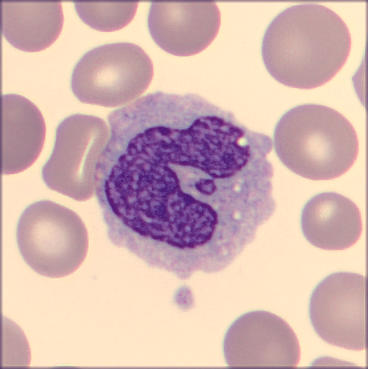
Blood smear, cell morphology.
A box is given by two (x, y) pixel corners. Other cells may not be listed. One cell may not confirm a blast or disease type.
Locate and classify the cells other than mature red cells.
Monocyte: (94, 87)-(272, 279)